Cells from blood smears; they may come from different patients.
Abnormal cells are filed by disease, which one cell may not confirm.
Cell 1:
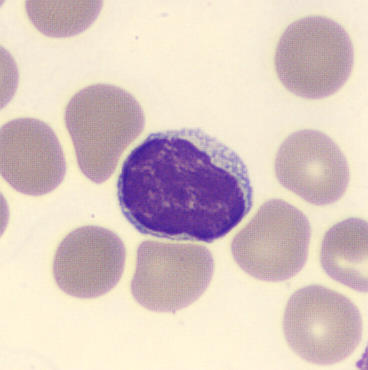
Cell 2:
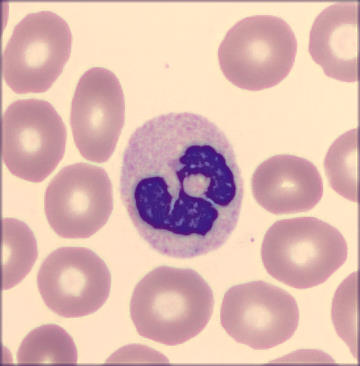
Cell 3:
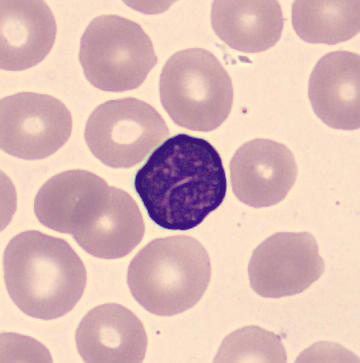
Cell 1: chronic lymphocytic leukemia cell
Cell 2: neutrophil
Cell 3: follicular lymphoma cell